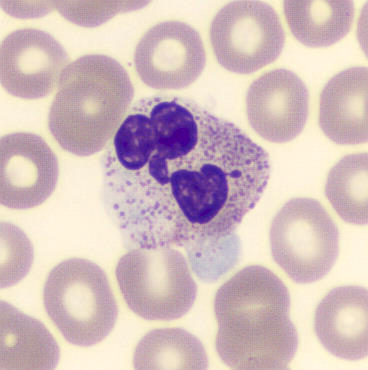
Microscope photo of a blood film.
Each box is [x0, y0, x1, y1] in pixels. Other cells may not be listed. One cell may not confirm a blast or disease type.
Neutrophil: [100, 95, 269, 278]